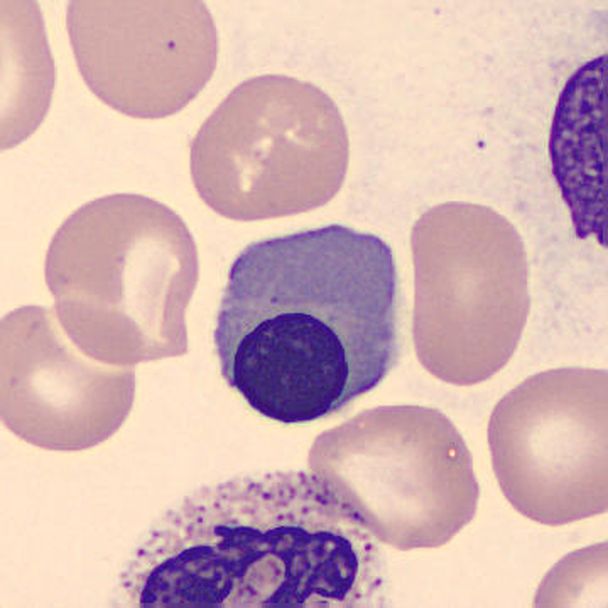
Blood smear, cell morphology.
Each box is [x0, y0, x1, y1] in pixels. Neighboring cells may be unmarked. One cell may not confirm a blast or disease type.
Erythroblast: [213, 222, 402, 425]